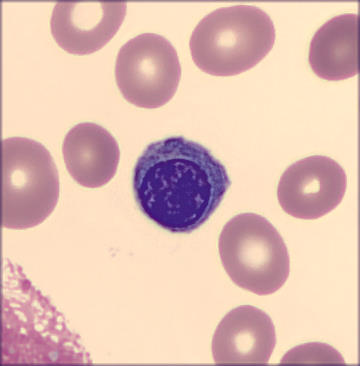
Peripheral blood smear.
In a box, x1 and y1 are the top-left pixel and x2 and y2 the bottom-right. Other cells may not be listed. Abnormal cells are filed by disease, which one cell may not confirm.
Erythroblast: x1=130 y1=134 x2=230 y2=234